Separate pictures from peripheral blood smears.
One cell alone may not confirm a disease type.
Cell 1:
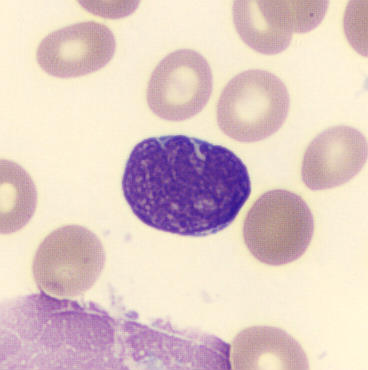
Mantle cell lymphoma cell.
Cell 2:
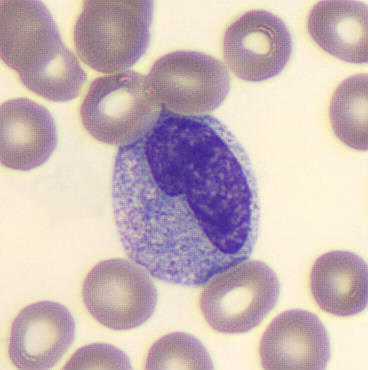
Metamyelocyte.